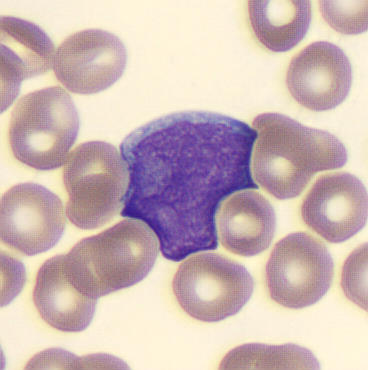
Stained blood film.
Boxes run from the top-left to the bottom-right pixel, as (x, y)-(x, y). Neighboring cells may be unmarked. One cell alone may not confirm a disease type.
Myeloblast: (115, 104)-(261, 262)